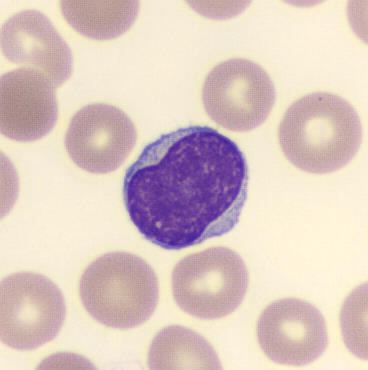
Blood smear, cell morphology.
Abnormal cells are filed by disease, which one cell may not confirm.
Marginal zone lymphoma cell.